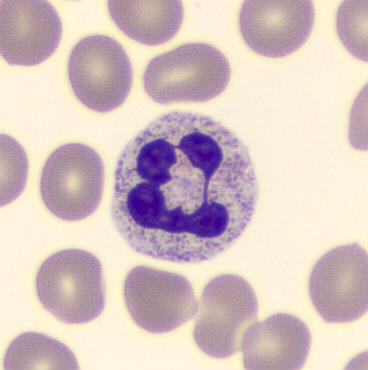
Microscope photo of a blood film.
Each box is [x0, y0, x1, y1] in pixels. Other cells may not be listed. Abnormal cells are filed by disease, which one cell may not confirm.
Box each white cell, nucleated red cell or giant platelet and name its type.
Neutrophil: [109, 108, 261, 266]